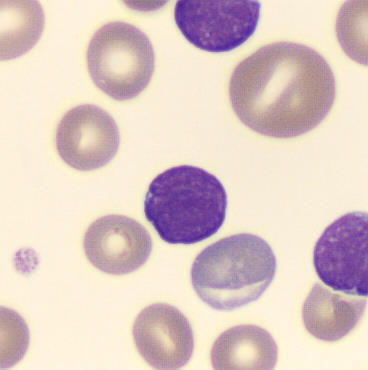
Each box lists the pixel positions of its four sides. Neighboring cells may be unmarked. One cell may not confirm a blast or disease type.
Microscope photo of a blood film.
Follicular lymphoma cell: left=140, top=163, right=230, bottom=245